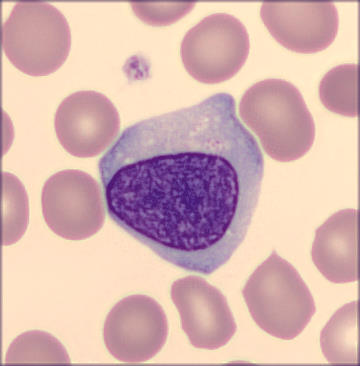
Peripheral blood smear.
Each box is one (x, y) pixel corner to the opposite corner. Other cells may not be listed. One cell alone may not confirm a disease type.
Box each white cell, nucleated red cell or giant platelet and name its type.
Hyperbasophilic/activated lymphocyte: (97, 97) to (265, 276)